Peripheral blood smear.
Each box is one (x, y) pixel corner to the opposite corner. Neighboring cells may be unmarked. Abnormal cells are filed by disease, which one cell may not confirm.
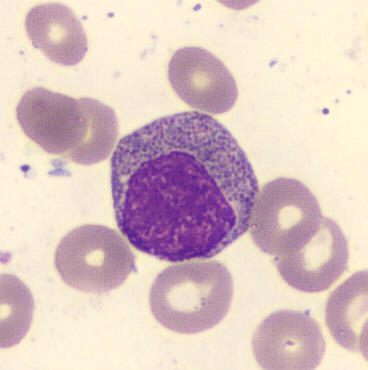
(109, 110) to (260, 263): myelocyte